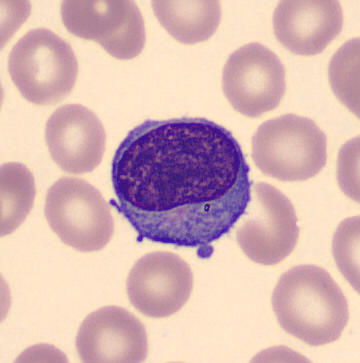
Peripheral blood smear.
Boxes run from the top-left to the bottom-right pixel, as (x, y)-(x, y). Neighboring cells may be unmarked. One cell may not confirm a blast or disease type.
(108, 115)-(253, 252): hyperbasophilic/activated lymphocyte